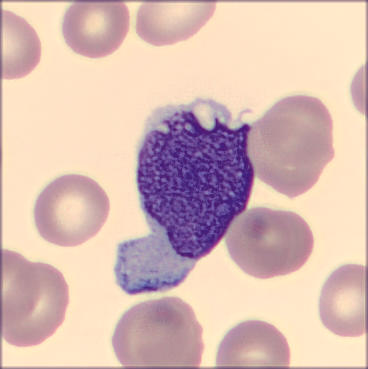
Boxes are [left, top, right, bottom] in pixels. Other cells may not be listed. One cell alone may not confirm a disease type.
Peripheral blood smear.
Myeloblast: [132, 98, 254, 266]